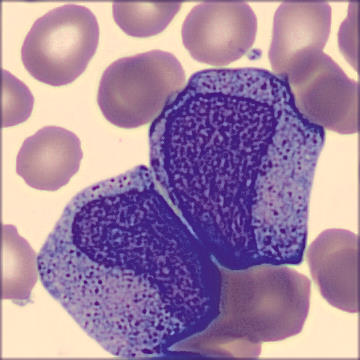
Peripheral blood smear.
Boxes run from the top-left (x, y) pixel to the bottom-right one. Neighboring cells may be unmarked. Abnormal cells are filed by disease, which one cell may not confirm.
(36, 164) to (231, 358): acute promyelocytic leukemia (AML-M3) cell
(149, 67) to (322, 264): acute promyelocytic leukemia (AML-M3) cell